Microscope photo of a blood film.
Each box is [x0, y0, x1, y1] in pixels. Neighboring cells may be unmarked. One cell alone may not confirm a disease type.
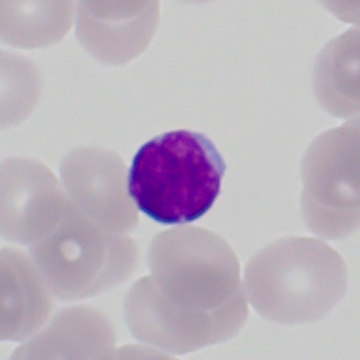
[124, 119, 231, 227]: follicular lymphoma cell